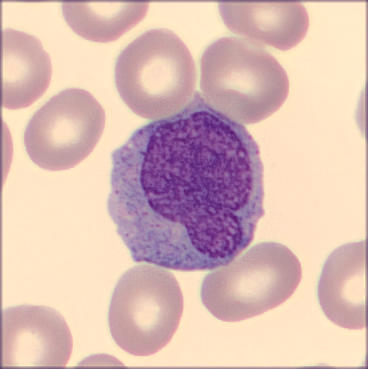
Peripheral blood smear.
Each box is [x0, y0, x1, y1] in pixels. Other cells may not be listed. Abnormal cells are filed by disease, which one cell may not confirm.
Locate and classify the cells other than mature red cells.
Monocyte: [105, 97, 266, 272]